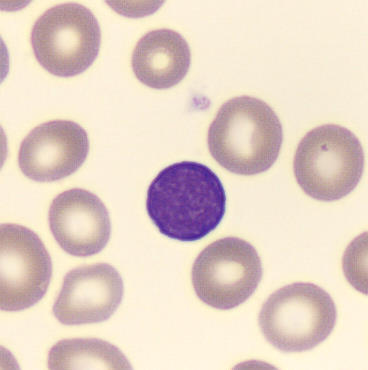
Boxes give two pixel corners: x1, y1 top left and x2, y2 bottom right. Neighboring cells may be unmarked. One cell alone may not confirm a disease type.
Blood smear, cell morphology.
x1=143 y1=157 x2=227 y2=241: follicular lymphoma cell